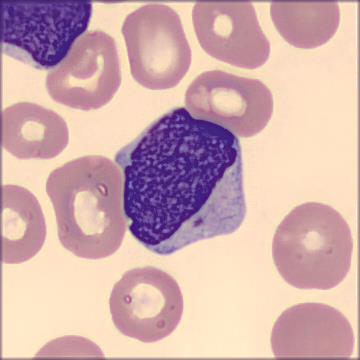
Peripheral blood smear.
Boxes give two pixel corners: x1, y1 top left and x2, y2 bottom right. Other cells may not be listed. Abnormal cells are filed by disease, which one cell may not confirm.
Undifferentiated blast: x1=116 y1=106 x2=248 y2=255